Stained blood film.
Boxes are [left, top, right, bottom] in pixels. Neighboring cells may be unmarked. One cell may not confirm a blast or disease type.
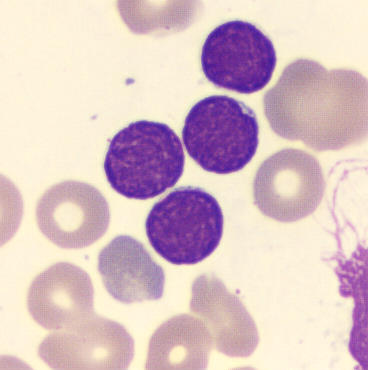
[102, 118, 185, 200]: follicular lymphoma cell
[142, 184, 226, 265]: follicular lymphoma cell
[180, 92, 259, 175]: follicular lymphoma cell
[197, 18, 279, 93]: follicular lymphoma cell
4 cells are marked: follicular lymphoma cell (4).